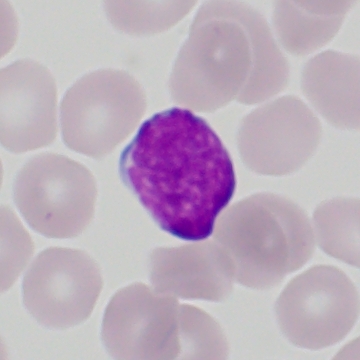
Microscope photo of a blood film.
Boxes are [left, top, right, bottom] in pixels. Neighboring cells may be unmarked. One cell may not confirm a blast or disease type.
Follicular lymphoma cell: [117, 103, 237, 242]